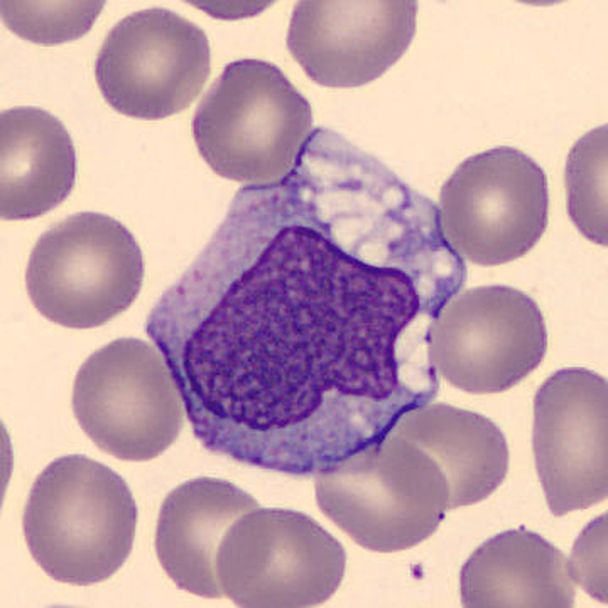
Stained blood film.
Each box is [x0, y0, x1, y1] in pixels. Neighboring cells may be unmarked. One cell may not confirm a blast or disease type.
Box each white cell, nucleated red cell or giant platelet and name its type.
Monocyte: [145, 129, 457, 481]